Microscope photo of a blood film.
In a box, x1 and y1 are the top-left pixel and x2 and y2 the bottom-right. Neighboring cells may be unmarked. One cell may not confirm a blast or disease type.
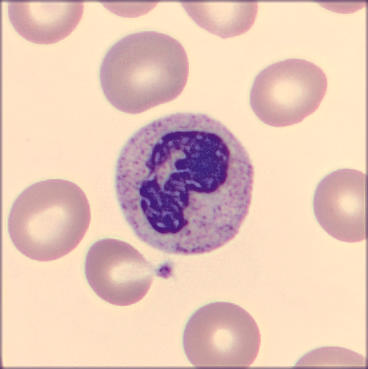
Neutrophil: x1=112 y1=108 x2=253 y2=256